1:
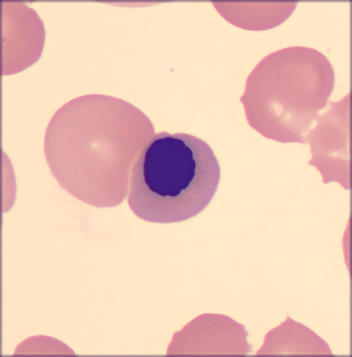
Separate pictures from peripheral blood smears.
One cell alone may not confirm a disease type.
Erythroblast.
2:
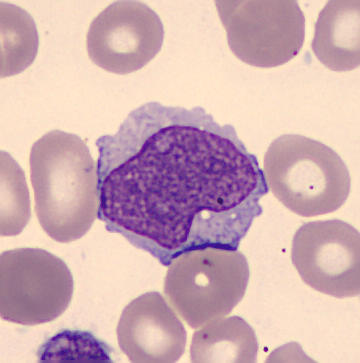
Mantle cell lymphoma cell.
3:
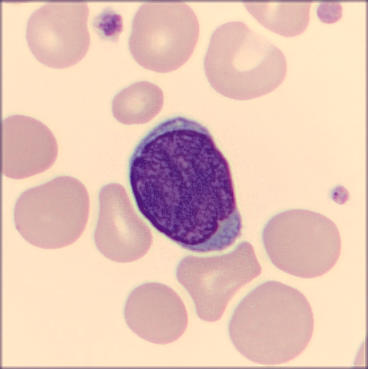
Sézary cell.